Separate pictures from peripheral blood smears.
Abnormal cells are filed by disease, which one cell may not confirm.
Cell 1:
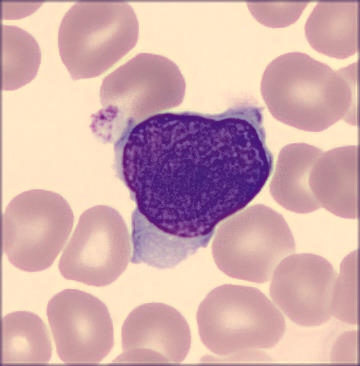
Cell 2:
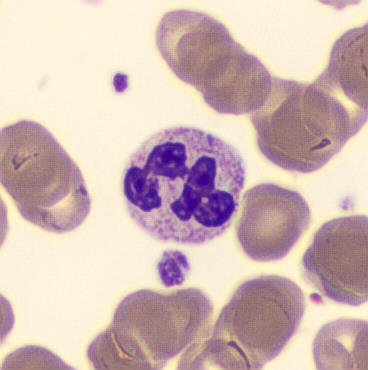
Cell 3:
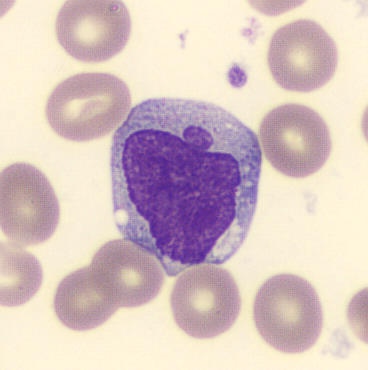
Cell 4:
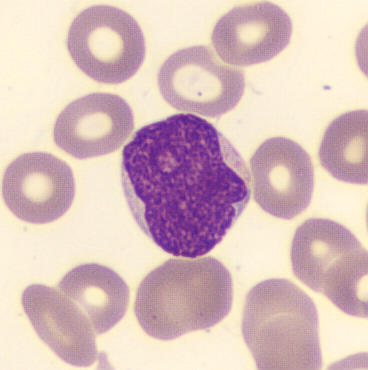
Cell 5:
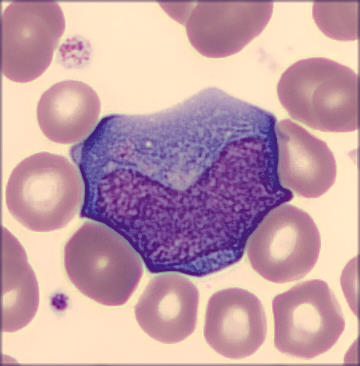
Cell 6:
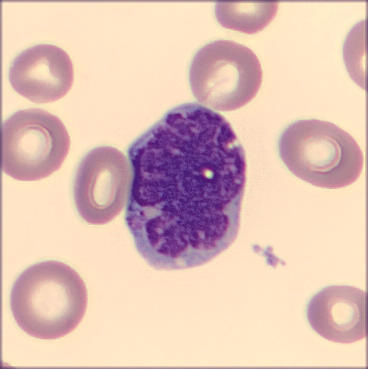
Cell 1: Sézary cell
Cell 2: neutrophil
Cell 3: monocyte
Cell 4: myeloblast
Cell 5: hyperbasophilic/activated lymphocyte
Cell 6: lymphoblast